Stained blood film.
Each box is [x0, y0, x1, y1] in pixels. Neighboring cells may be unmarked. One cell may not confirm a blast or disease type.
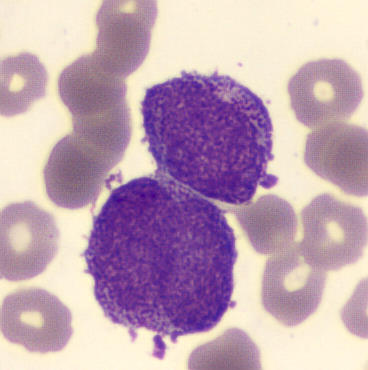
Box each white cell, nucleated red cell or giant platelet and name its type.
Acute promyelocytic leukemia (AML-M3) cell: [81, 177, 238, 337]
Acute promyelocytic leukemia (AML-M3) cell: [139, 66, 277, 206]